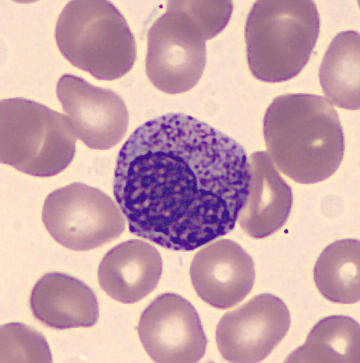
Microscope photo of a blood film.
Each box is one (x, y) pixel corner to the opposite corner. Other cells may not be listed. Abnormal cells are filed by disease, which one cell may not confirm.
(110, 112) to (253, 254): metamyelocyte